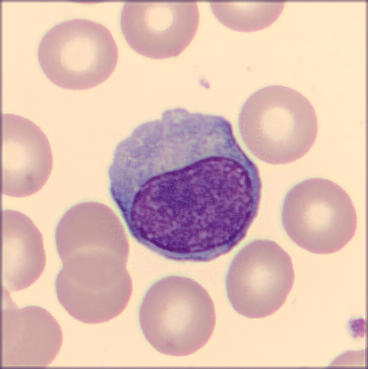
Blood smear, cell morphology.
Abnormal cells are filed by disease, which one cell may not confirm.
This is a hyperbasophilic/activated lymphocyte.